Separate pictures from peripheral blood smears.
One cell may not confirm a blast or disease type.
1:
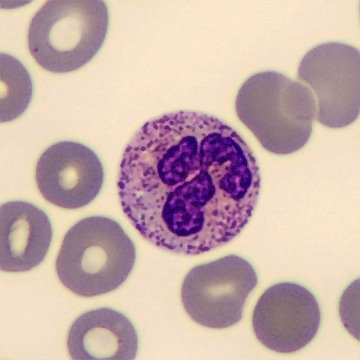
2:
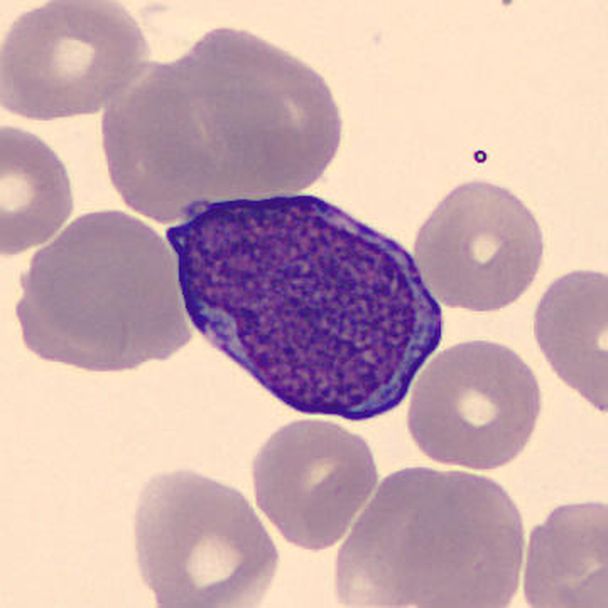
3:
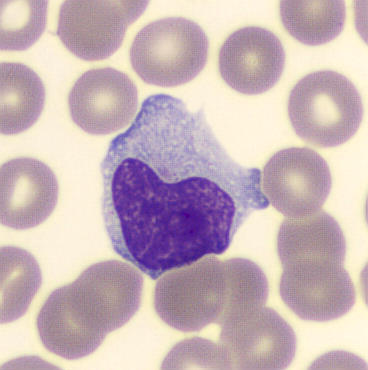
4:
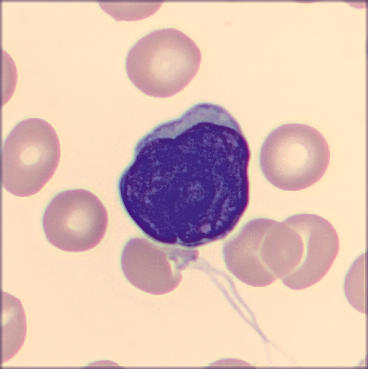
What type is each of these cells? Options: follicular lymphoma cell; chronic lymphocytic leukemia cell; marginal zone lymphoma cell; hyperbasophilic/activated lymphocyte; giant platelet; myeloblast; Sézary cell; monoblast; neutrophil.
1: neutrophil
2: myeloblast
3: hyperbasophilic/activated lymphocyte
4: Sézary cell